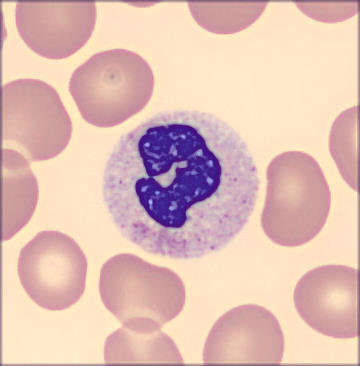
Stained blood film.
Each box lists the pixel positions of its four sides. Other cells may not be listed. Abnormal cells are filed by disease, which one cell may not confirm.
Neutrophil: left=99, top=107, right=257, bottom=261